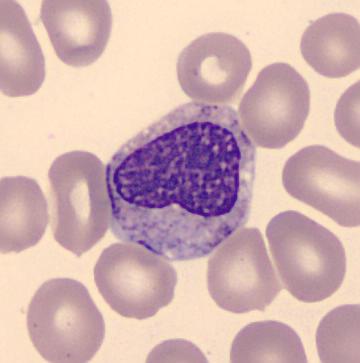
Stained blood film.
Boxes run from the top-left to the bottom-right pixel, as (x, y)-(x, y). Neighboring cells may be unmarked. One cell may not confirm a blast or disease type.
(104, 98)-(258, 262): metamyelocyte